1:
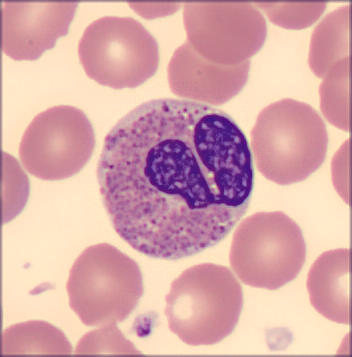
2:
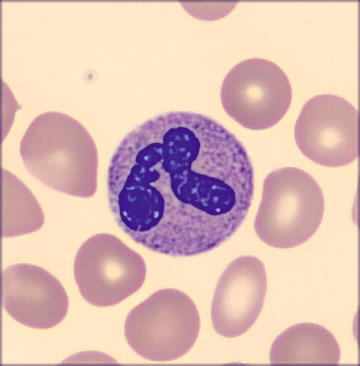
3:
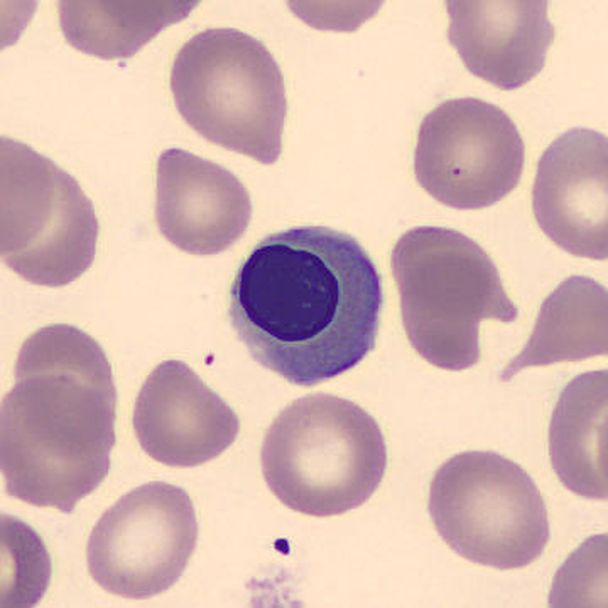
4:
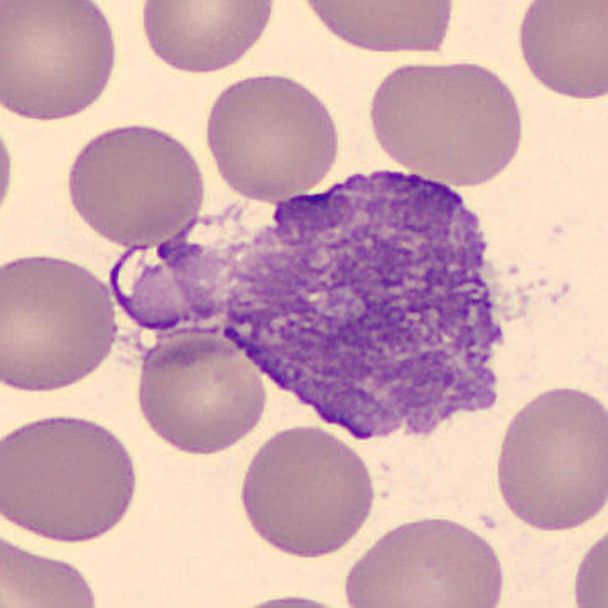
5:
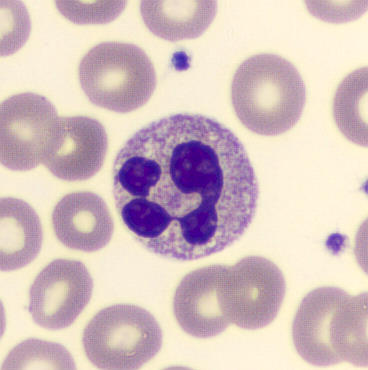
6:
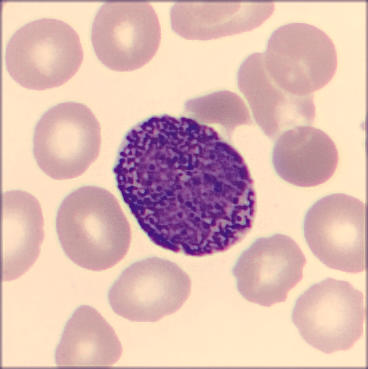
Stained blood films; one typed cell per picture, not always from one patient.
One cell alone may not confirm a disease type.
1: eosinophil
2: neutrophil
3: erythroblast
4: lysed cell
5: neutrophil
6: basophil